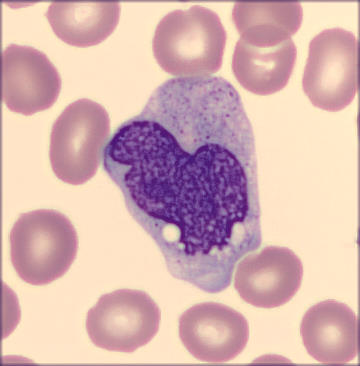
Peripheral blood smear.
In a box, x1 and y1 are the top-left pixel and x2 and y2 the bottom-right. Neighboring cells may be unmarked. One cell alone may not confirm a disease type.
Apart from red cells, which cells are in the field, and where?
Monocyte: x1=101 y1=70 x2=263 y2=288